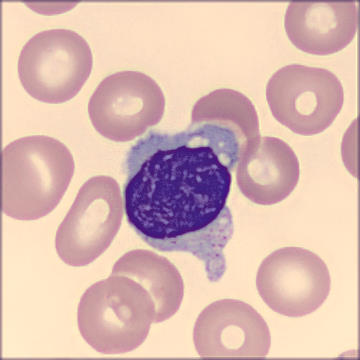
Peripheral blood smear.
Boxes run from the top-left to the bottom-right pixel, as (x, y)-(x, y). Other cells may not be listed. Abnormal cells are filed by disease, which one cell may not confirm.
Large granular lymphocyte: (123, 120)-(237, 264)